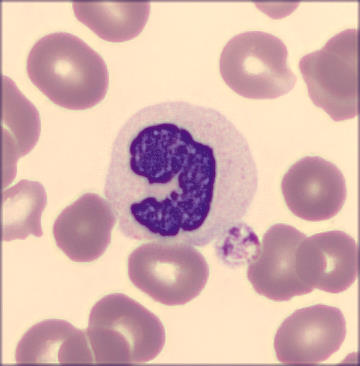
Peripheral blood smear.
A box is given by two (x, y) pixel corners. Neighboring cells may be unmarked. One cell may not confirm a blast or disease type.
Neutrophil: (103, 99)-(256, 248)